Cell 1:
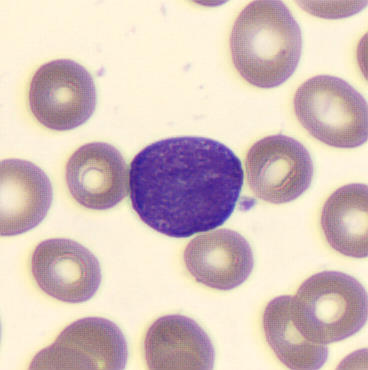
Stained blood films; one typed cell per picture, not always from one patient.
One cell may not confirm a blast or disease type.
Lymphoblast.
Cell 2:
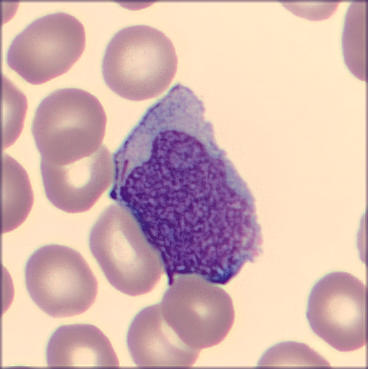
Myeloblast.
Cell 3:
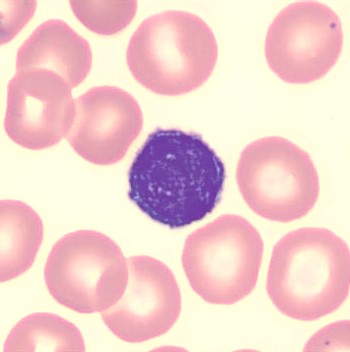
Lymphocyte.
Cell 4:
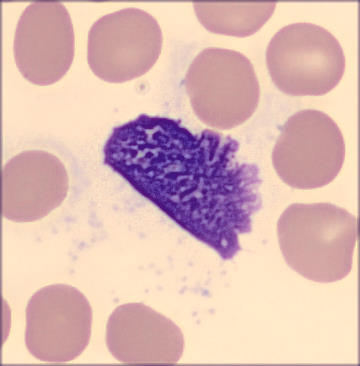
Lysed cell.
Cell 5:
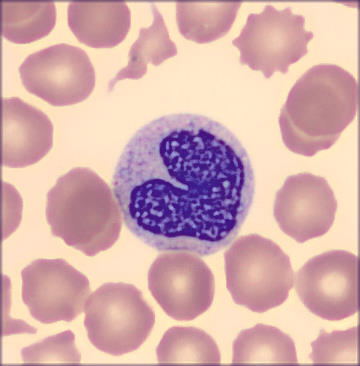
Metamyelocyte.
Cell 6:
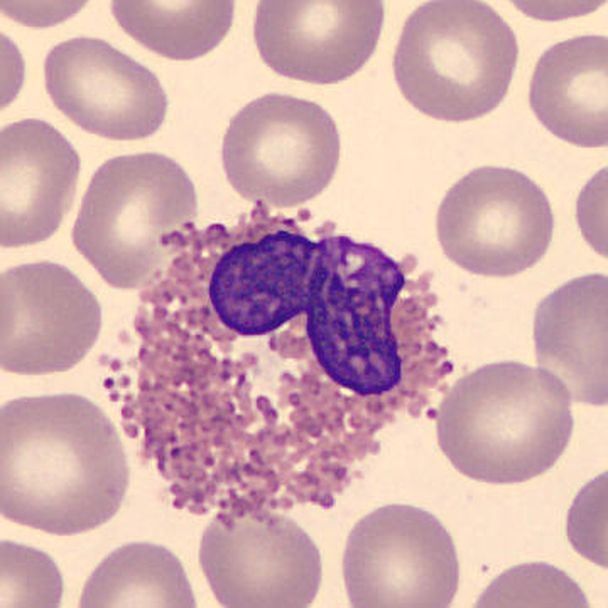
Eosinophil.
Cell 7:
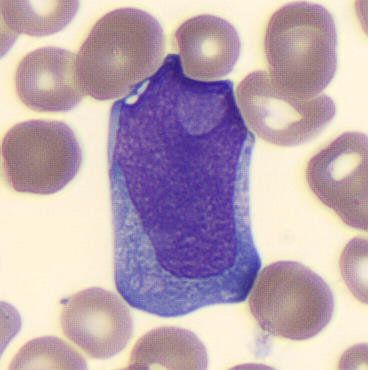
Undifferentiated blast.
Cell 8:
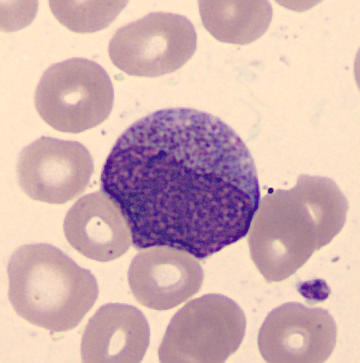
Promyelocyte.